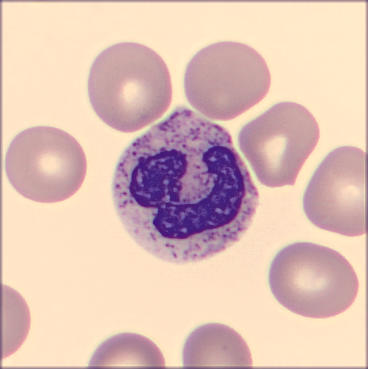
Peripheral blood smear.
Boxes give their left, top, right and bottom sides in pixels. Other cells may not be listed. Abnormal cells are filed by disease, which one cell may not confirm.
left=110, top=108, right=258, bottom=265: neutrophil